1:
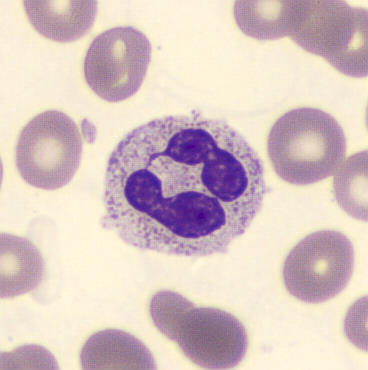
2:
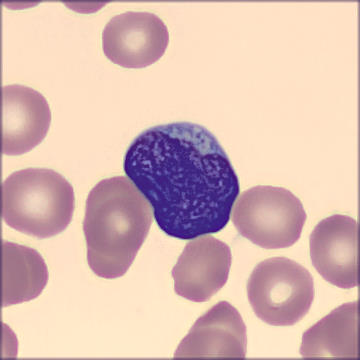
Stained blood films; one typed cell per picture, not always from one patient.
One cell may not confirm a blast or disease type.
1: neutrophil
2: undifferentiated blast